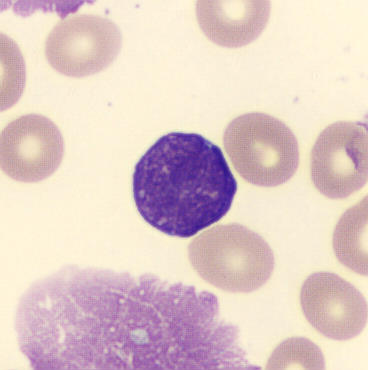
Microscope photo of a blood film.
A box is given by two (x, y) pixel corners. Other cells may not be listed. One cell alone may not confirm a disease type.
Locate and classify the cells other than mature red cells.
Lysed cell: (16, 258)-(253, 366)
Mantle cell lymphoma cell: (130, 129)-(239, 239)